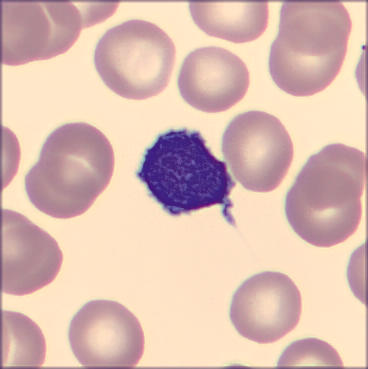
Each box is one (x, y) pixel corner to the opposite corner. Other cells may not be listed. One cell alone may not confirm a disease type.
Peripheral blood smear.
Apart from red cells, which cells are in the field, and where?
Lymphocyte: (135, 126) to (230, 218)